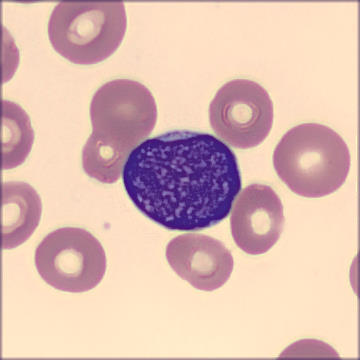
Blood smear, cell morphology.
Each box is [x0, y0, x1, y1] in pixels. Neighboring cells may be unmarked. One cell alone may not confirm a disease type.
Lymphoblast: [121, 128, 242, 233]